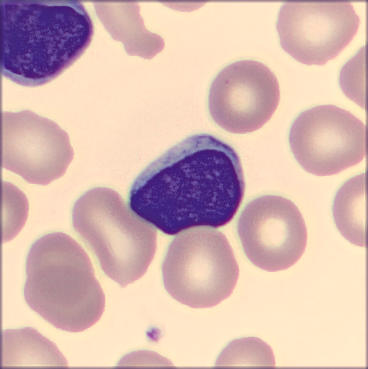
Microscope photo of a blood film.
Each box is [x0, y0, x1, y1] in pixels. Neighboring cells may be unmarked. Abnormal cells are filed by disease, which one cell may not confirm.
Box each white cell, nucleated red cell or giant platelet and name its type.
Chronic lymphocytic leukemia cell: [0, 0, 91, 109]
Chronic lymphocytic leukemia cell: [127, 132, 245, 235]